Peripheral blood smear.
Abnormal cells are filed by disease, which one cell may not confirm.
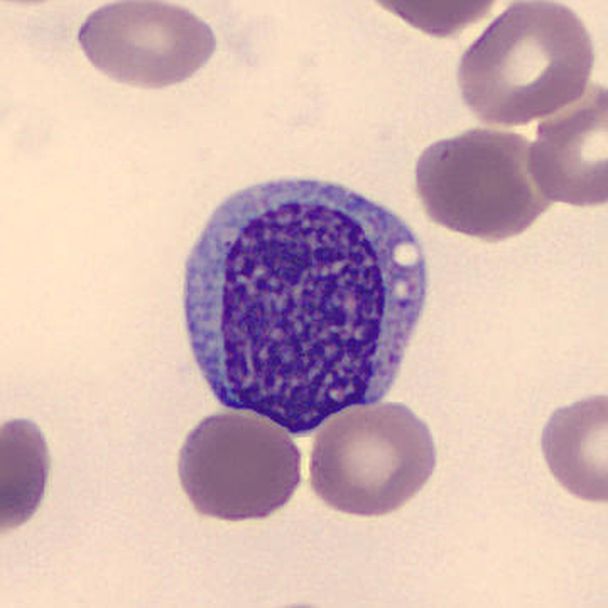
Cell type: myelocyte.